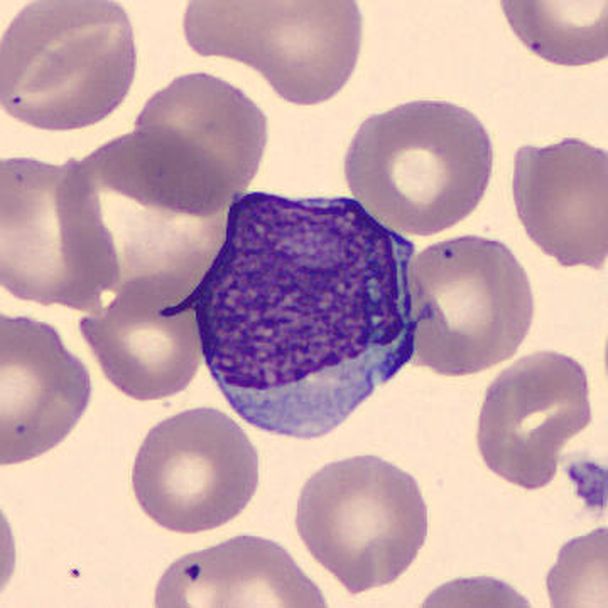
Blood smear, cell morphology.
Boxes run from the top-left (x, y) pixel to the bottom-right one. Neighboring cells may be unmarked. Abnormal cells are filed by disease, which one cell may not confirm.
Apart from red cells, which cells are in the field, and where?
Myeloblast: (191, 191) to (417, 440)